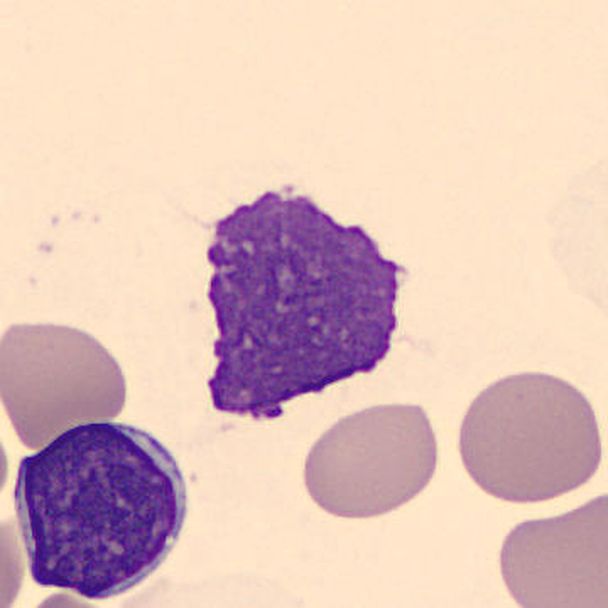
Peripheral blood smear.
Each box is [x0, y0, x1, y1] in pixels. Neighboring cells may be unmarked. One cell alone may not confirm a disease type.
[18, 388, 174, 584]: lymphocyte
[204, 184, 405, 420]: lysed cell